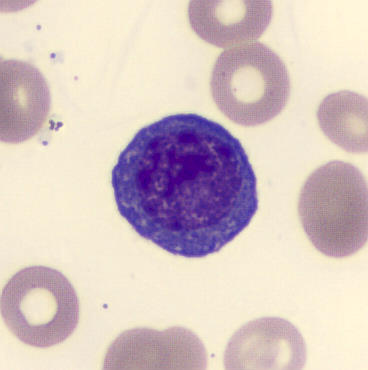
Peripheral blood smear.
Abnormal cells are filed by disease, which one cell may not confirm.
Hyperbasophilic/activated lymphocyte.